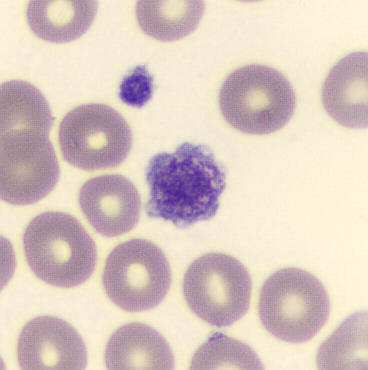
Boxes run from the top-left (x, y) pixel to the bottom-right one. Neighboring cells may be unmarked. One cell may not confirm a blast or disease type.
Stained blood film.
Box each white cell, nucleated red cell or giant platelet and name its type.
Giant platelet: (144, 137) to (228, 228)